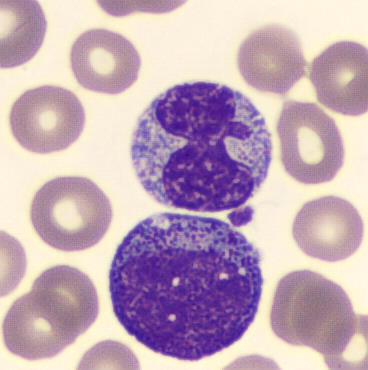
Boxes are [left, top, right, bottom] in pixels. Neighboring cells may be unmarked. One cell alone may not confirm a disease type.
Stained blood film.
Promyelocyte: [106, 208, 265, 363]